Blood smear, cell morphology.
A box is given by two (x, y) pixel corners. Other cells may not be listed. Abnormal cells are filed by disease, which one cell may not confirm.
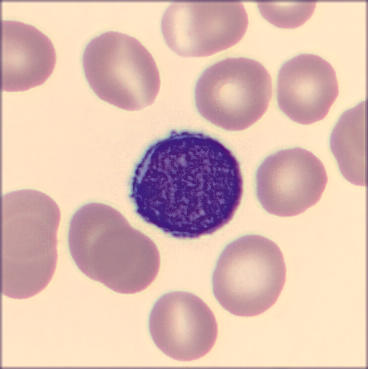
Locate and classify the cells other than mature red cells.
Lymphoblast: (128, 127)-(243, 240)